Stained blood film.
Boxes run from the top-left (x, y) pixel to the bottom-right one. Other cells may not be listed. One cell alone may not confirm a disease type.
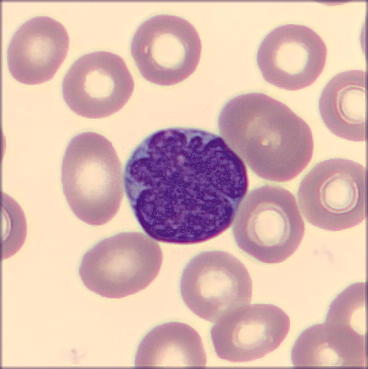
Lymphoblast: (122, 124) to (248, 247)